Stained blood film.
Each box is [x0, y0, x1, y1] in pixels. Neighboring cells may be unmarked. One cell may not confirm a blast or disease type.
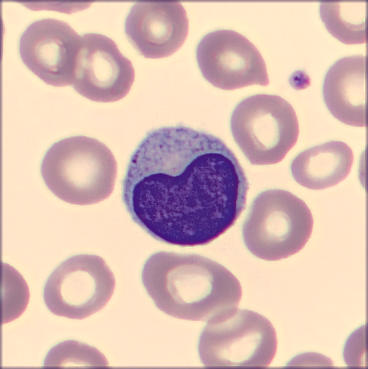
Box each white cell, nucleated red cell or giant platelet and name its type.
Large granular lymphocyte: [121, 123, 249, 248]